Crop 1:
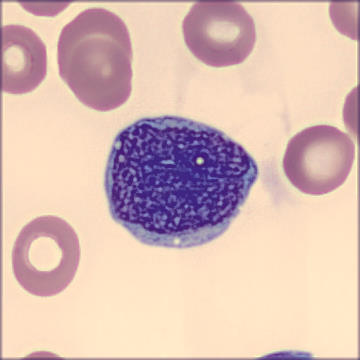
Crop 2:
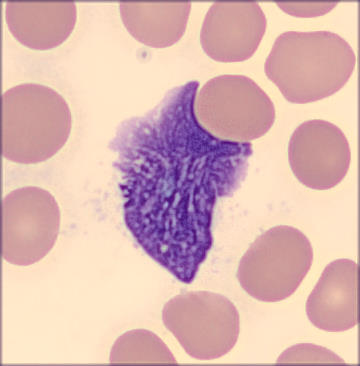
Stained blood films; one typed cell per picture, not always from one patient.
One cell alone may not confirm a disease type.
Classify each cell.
Crop 1: undifferentiated blast
Crop 2: lysed cell